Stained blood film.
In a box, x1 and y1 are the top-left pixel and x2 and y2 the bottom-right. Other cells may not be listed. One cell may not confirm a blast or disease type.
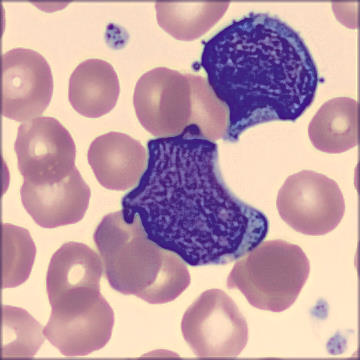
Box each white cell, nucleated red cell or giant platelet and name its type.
Lymphoblast: x1=122 y1=121 x2=266 y2=269
Lymphoblast: x1=200 y1=8 x2=322 y2=138